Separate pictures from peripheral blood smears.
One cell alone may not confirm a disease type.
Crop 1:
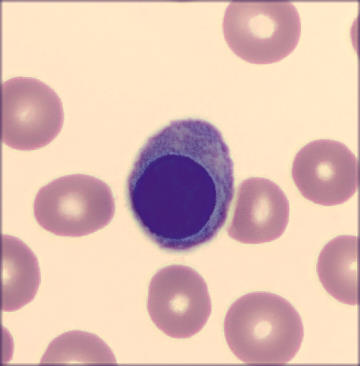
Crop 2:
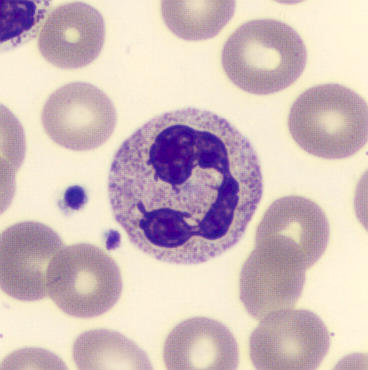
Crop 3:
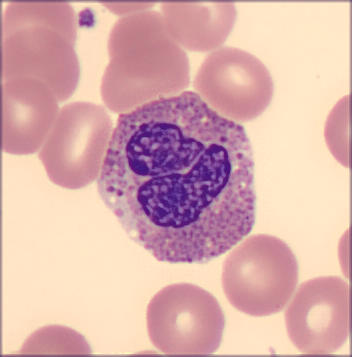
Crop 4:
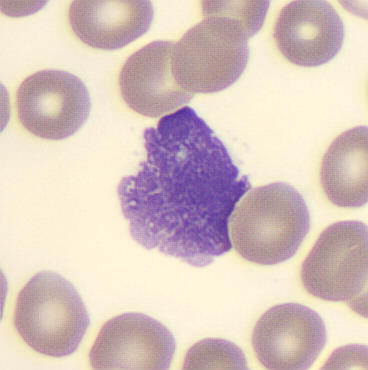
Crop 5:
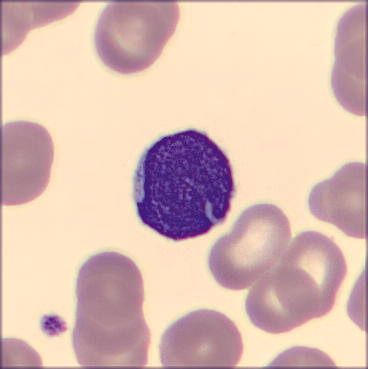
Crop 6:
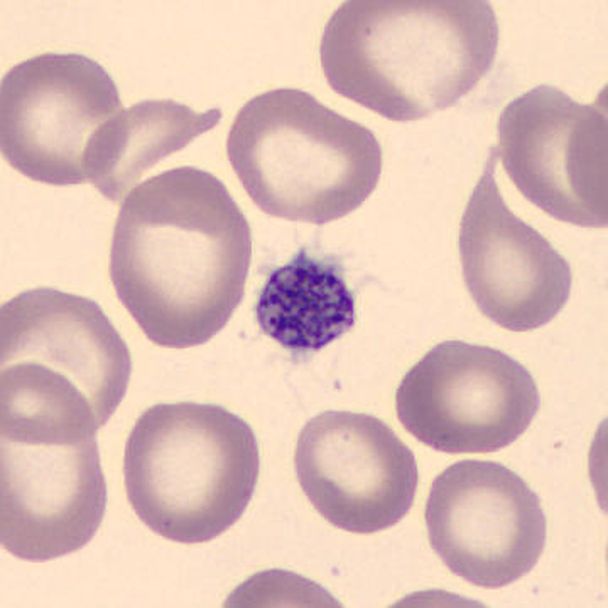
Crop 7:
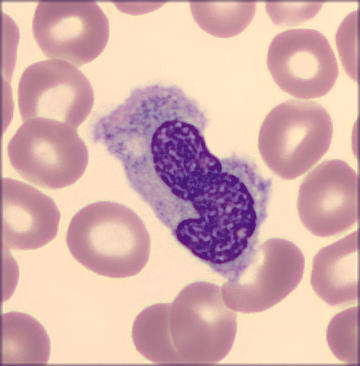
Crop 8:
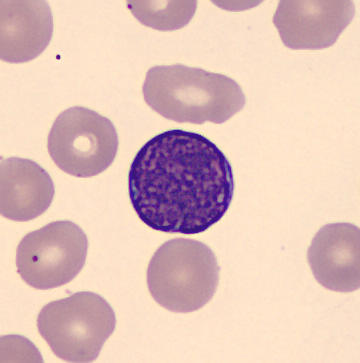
Crop 1: erythroblast
Crop 2: neutrophil
Crop 3: eosinophil
Crop 4: lysed cell
Crop 5: lymphoblast
Crop 6: giant platelet
Crop 7: monocyte
Crop 8: lymphoblast